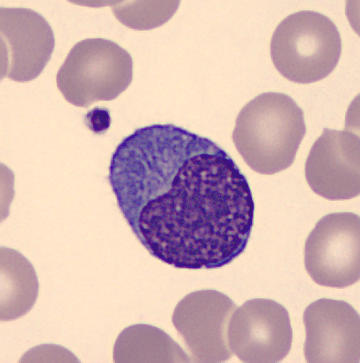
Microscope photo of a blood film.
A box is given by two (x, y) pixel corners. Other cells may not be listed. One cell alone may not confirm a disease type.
Hyperbasophilic/activated lymphocyte: (106, 120)-(256, 271)